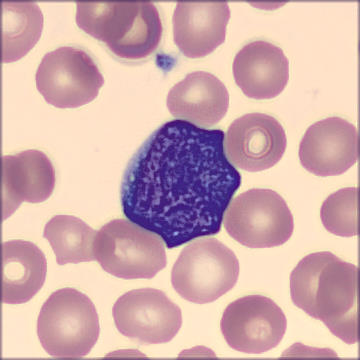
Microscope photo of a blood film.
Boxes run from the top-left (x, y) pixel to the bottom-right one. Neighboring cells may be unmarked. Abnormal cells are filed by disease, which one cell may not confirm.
(119, 118) to (242, 250): lymphoblast